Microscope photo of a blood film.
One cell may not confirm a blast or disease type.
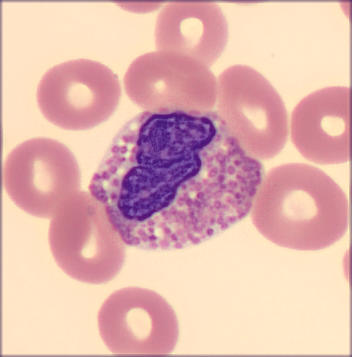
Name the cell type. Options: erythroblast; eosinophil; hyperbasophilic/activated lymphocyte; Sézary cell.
Eosinophil.